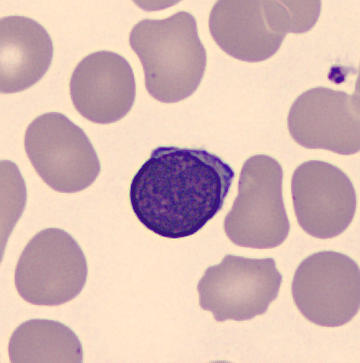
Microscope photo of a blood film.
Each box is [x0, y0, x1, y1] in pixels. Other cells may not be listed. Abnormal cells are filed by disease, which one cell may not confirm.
Sézary cell: [127, 142, 234, 239]